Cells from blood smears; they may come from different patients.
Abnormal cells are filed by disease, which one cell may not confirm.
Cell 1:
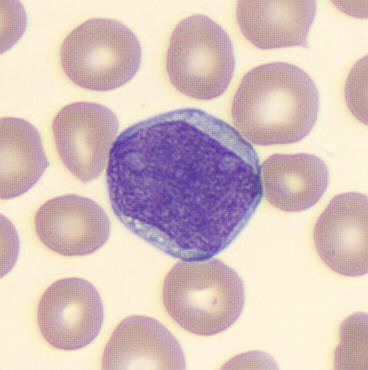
Mantle cell lymphoma cell.
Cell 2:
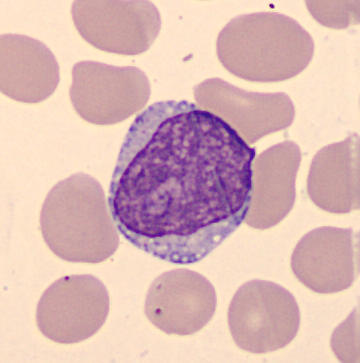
Mantle cell lymphoma cell.
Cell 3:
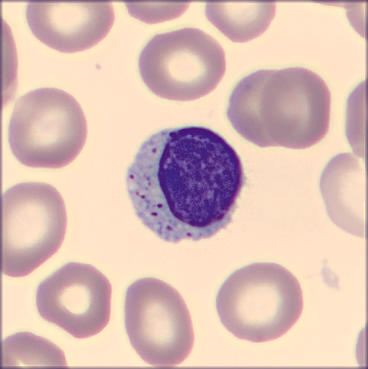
Large granular lymphocyte.
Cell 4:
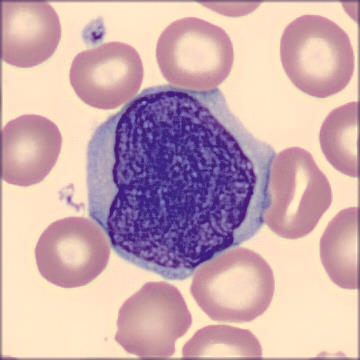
Sézary cell.